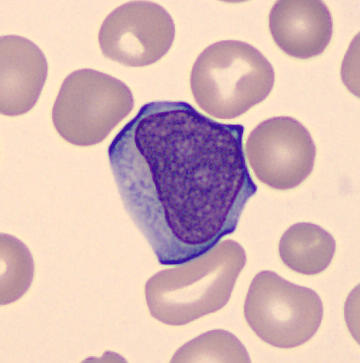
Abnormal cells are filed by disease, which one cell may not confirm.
Stained blood film.
Hyperbasophilic/activated lymphocyte.